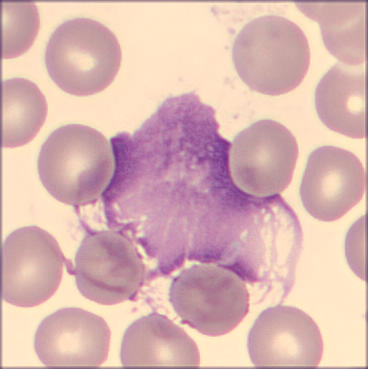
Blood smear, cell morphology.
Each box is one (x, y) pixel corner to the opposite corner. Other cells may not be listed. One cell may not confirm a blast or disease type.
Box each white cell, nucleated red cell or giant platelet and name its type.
Lysed cell: (100, 101) to (246, 288)